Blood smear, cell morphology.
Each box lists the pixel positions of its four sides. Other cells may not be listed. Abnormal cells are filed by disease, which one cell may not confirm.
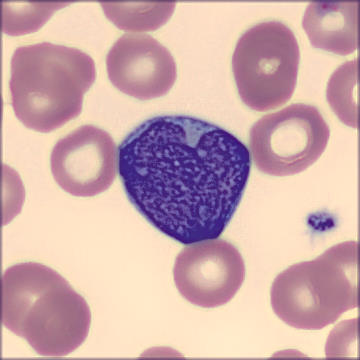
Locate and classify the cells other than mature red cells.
Undifferentiated blast: left=117, top=111, right=252, bottom=244